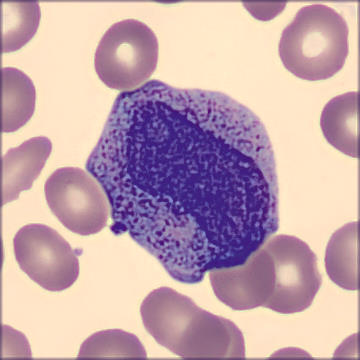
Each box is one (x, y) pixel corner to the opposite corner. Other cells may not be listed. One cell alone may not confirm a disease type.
Blood smear, cell morphology.
Acute promyelocytic leukemia (AML-M3) cell: (85, 75) to (282, 284)